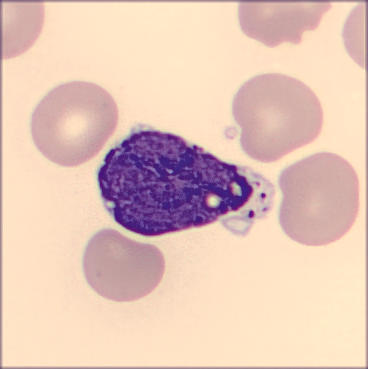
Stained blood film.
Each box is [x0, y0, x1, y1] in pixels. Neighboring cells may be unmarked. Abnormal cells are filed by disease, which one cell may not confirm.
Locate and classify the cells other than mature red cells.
Basophil: [94, 125, 269, 238]